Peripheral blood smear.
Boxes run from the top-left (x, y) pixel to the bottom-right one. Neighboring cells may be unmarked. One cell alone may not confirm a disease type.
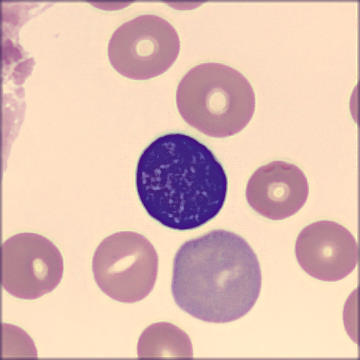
(133, 131) to (228, 233): lymphoblast